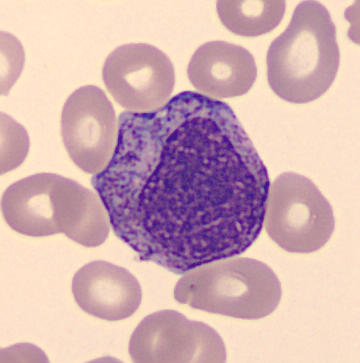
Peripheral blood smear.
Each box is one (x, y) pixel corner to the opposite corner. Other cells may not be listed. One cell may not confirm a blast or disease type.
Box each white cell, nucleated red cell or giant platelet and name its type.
Promyelocyte: (91, 86) to (272, 275)